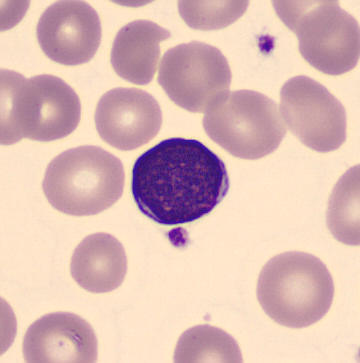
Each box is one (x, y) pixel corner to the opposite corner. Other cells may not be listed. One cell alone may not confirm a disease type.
Microscope photo of a blood film.
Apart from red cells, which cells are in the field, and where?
Chronic lymphocytic leukemia cell: (129, 134) to (228, 226)